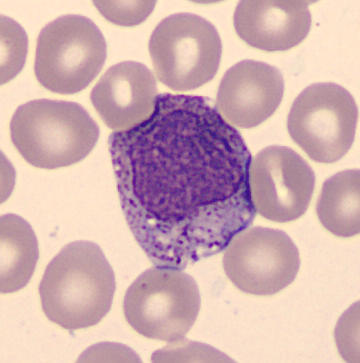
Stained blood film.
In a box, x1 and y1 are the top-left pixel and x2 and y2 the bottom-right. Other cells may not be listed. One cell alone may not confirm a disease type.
Promyelocyte: x1=107 y1=92 x2=257 y2=271